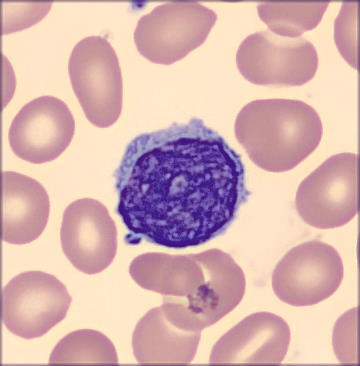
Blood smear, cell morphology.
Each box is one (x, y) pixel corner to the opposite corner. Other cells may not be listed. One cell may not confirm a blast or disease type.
Chronic lymphocytic leukemia cell: (111, 117) to (249, 251)